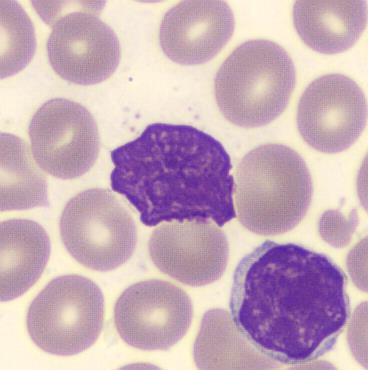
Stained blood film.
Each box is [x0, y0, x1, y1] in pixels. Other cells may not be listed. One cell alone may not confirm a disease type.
Lysed cell: [109, 120, 235, 228]
Marginal zone lymphoma cell: [228, 249, 354, 355]